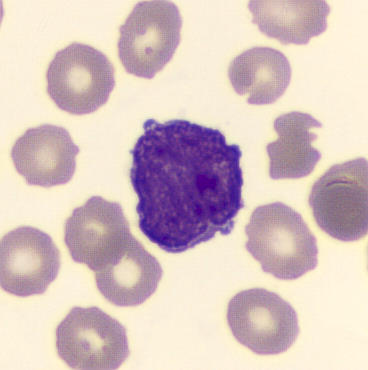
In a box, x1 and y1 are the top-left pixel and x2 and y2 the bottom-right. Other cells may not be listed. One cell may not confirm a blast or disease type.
Blood smear, cell morphology.
Acute promyelocytic leukemia (AML-M3) cell: x1=127 y1=114 x2=245 y2=254